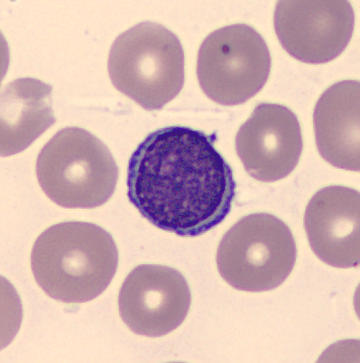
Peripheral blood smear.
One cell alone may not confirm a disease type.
Chronic lymphocytic leukemia cell.